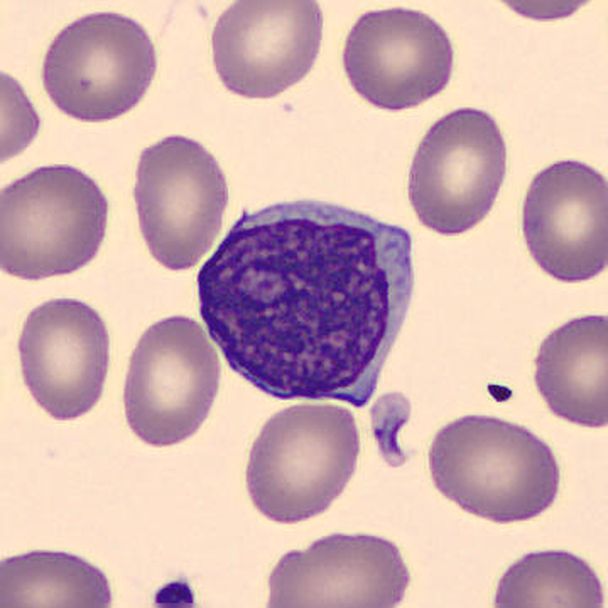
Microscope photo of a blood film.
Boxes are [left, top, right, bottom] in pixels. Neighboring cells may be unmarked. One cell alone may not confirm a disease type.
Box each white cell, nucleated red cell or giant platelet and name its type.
Marginal zone lymphoma cell: [197, 193, 420, 407]